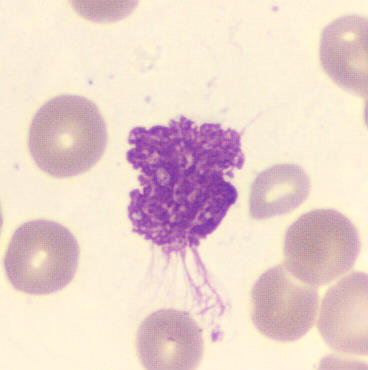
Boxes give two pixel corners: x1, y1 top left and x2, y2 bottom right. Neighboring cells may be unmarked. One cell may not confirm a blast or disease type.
Microscope photo of a blood film.
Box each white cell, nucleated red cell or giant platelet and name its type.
Lysed cell: x1=123 y1=114 x2=247 y2=259